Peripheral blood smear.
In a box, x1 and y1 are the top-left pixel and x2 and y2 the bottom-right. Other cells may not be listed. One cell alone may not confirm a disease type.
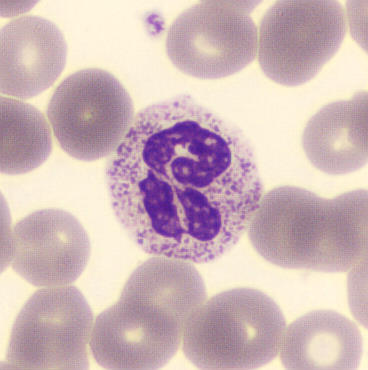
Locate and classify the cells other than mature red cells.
Neutrophil: x1=103 y1=93 x2=262 y2=265